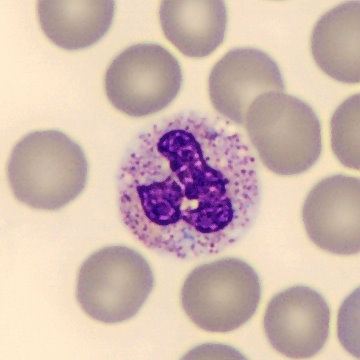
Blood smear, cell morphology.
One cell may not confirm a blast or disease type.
This is a neutrophil.